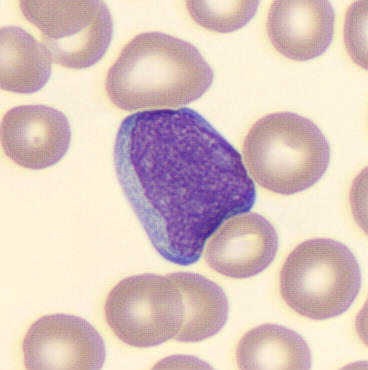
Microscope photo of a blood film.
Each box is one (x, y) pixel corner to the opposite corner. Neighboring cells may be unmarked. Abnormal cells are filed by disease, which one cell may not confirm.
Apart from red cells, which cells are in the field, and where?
Lymphoblast: (109, 104) to (256, 267)